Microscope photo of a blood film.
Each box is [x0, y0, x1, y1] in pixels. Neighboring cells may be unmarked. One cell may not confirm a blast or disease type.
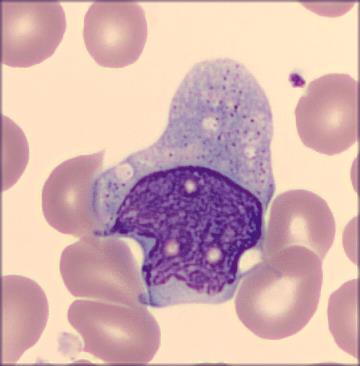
Monocyte: [95, 48, 277, 313]